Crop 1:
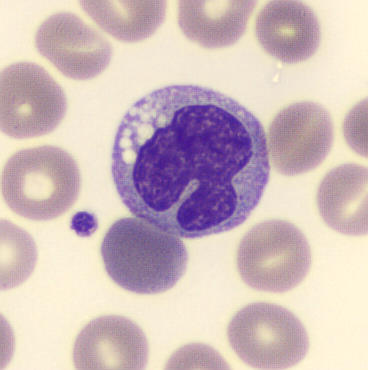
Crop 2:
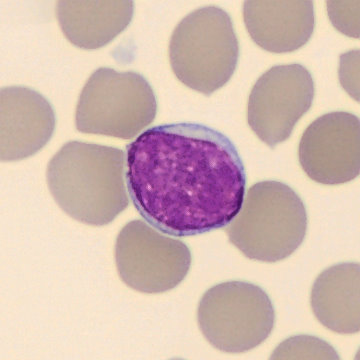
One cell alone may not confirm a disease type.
Cells from blood smears; they may come from different patients.
Crop 1: monocyte
Crop 2: chronic lymphocytic leukemia cell